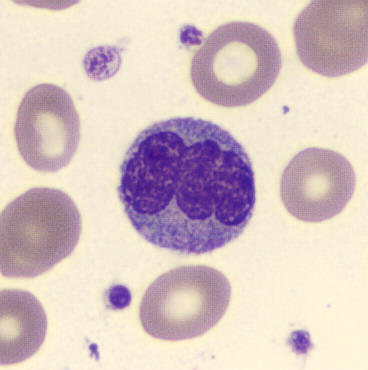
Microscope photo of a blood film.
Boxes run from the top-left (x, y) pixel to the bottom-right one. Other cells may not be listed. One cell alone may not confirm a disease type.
Monocyte: (115, 114) to (260, 259)